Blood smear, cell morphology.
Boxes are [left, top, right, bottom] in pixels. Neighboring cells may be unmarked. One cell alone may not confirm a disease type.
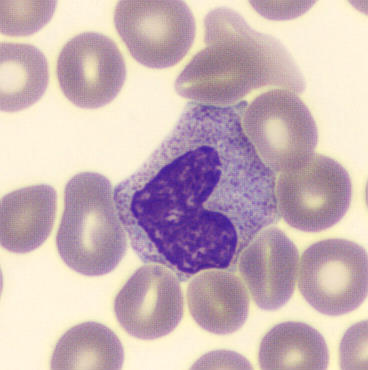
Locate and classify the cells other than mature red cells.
Metamyelocyte: [111, 102, 281, 281]